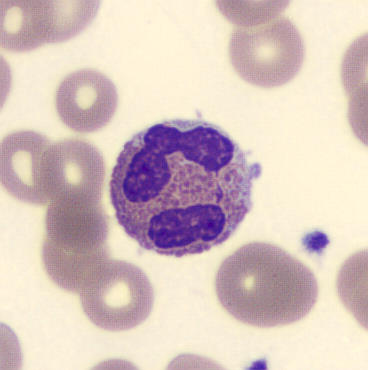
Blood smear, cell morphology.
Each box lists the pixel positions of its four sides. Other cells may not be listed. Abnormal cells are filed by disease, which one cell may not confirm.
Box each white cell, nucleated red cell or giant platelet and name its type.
Eosinophil: left=106, top=116, right=257, bottom=261